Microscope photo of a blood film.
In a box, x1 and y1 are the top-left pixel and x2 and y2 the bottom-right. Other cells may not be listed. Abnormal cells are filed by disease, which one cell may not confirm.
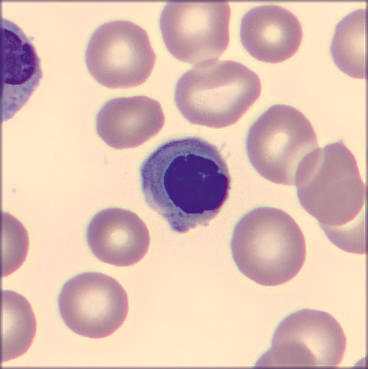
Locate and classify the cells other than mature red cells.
Erythroblast: x1=139 y1=134 x2=231 y2=231